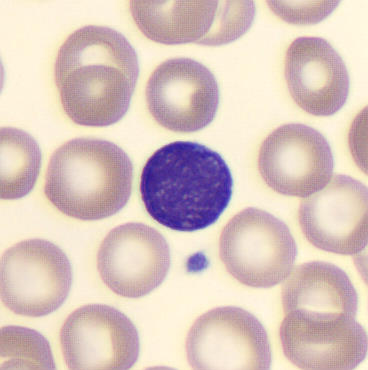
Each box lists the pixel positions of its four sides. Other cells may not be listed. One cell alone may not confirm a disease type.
Peripheral blood smear.
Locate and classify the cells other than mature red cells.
Lymphoblast: left=137, top=136, right=237, bottom=232